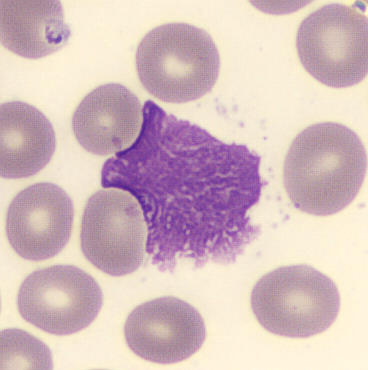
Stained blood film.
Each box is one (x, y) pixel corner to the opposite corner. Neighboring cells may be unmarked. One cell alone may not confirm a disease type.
Lysed cell: (98, 103) to (264, 273)